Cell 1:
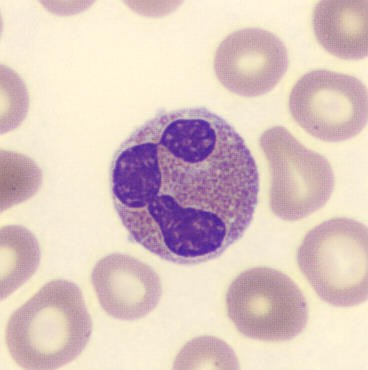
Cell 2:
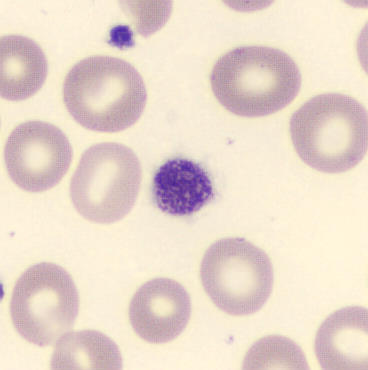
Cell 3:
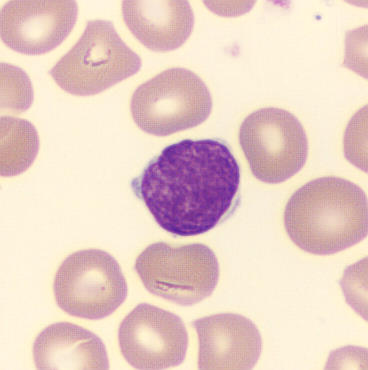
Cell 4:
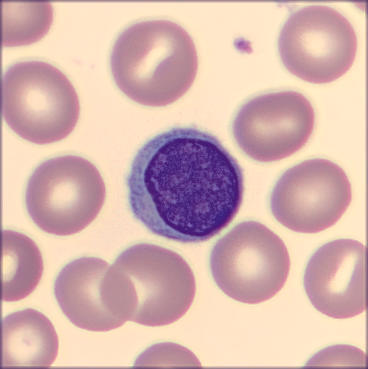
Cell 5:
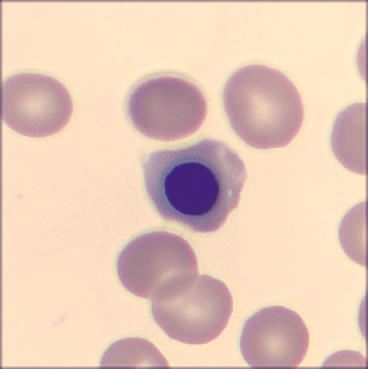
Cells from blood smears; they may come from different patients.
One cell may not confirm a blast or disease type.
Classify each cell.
Cell 1: eosinophil
Cell 2: giant platelet
Cell 3: Sézary cell
Cell 4: lymphocyte
Cell 5: erythroblast